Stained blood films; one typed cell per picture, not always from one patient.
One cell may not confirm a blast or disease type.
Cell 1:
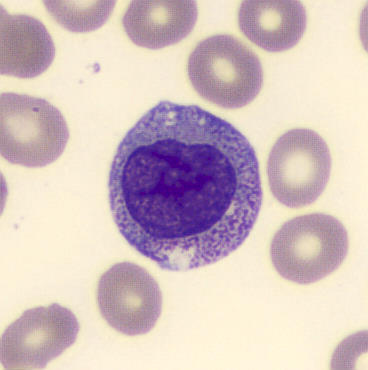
Myelocyte.
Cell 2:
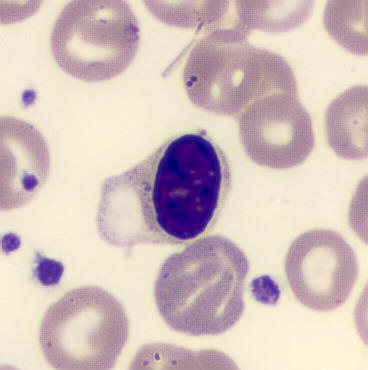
Erythroblast.
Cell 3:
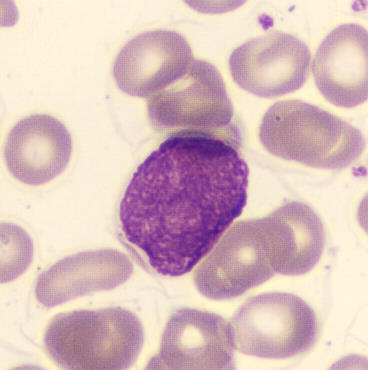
Lymphoblast.
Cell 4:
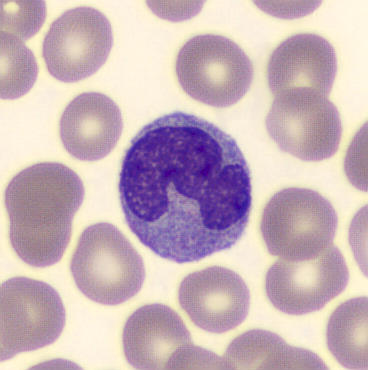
Monocyte.